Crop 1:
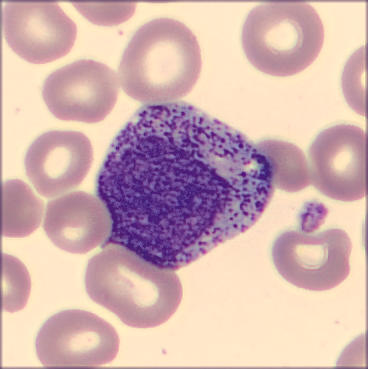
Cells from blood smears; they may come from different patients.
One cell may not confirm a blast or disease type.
Myelocyte.
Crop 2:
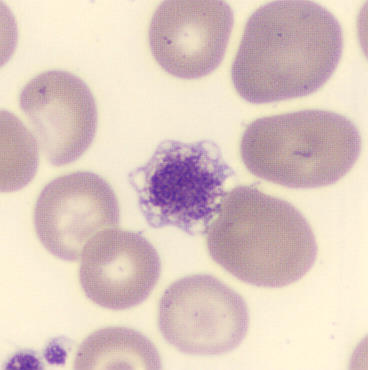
Giant platelet.
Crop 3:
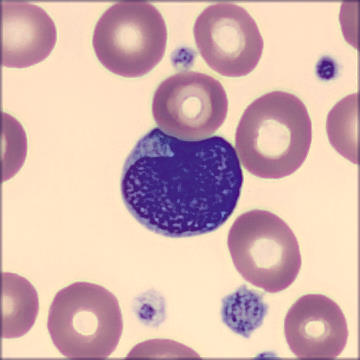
Undifferentiated blast.
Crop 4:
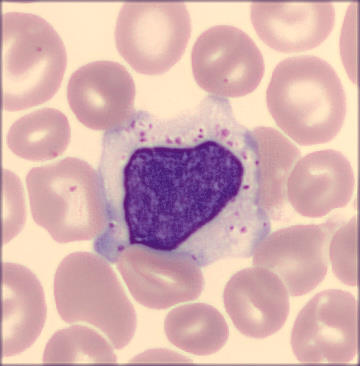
Large granular lymphocyte.
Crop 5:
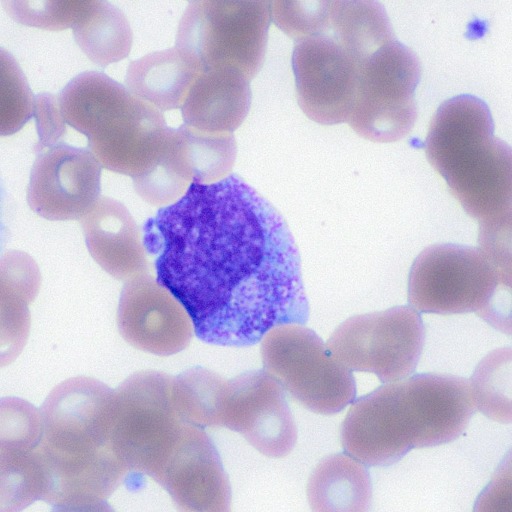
Promyelocyte.
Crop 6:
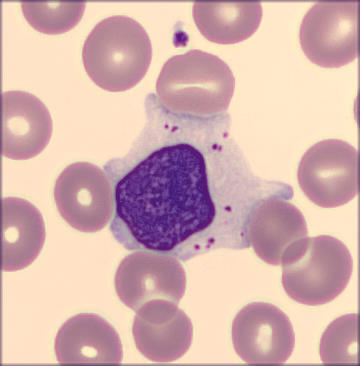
Large granular lymphocyte.
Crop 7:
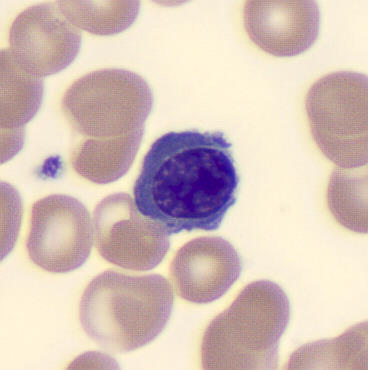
Erythroblast.
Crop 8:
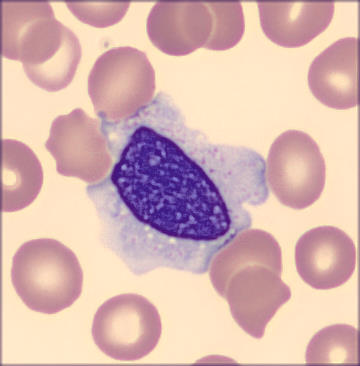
Marginal zone lymphoma cell.